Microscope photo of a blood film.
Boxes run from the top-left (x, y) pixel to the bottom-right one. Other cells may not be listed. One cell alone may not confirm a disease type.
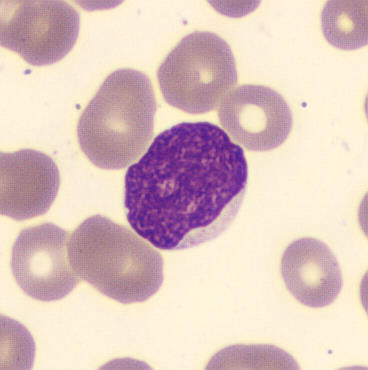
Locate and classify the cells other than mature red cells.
Myeloblast or undifferentiated blast (labeled differently on repeated readings): (122, 119) to (252, 253)